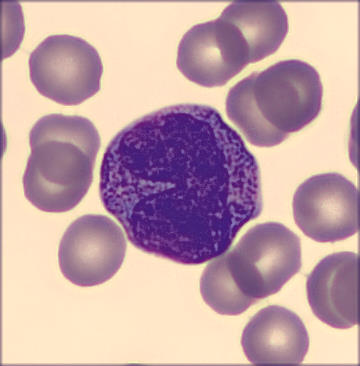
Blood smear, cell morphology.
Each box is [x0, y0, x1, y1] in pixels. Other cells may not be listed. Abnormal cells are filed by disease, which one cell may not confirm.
Metamyelocyte: [96, 102, 263, 265]